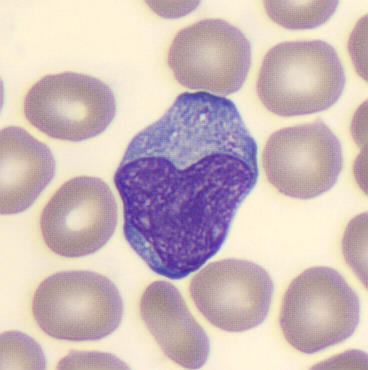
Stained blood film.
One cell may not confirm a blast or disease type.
Cell type: hyperbasophilic/activated lymphocyte.